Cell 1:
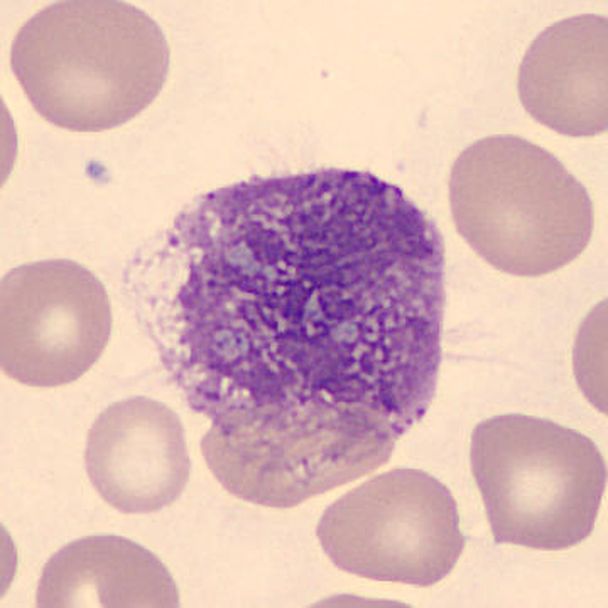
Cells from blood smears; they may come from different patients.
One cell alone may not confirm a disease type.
Lysed cell.
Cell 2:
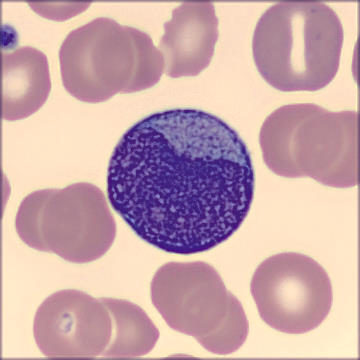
Myeloblast.
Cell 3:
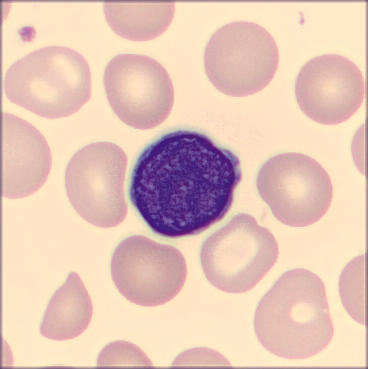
Sézary cell.
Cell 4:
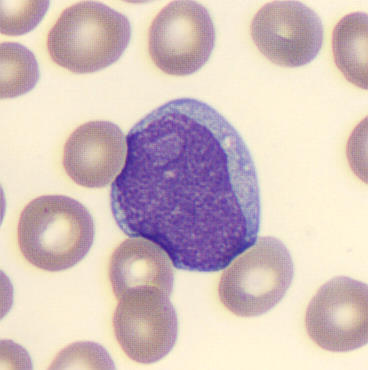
Myeloblast.
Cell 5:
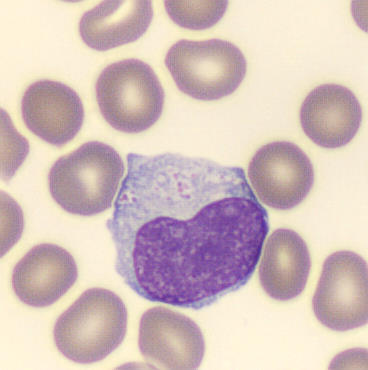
Large granular lymphocyte.
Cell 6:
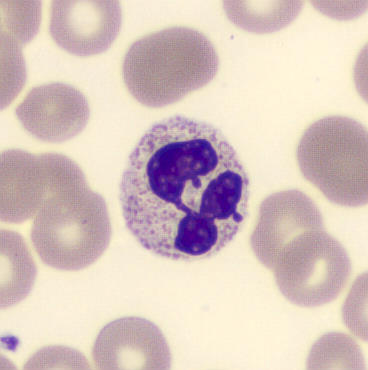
Neutrophil.